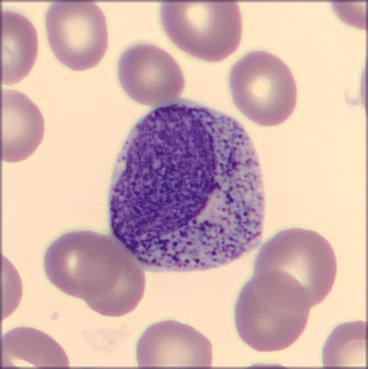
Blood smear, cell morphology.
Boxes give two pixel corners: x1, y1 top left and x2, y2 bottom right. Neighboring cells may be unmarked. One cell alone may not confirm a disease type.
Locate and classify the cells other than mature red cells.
Myelocyte: x1=104 y1=99 x2=266 y2=274